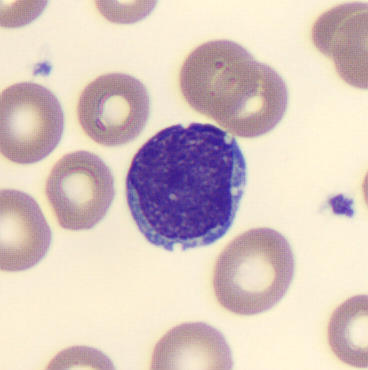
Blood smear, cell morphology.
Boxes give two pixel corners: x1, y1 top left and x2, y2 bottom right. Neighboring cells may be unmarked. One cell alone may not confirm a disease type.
x1=123 y1=119 x2=251 y2=253: lymphoblast